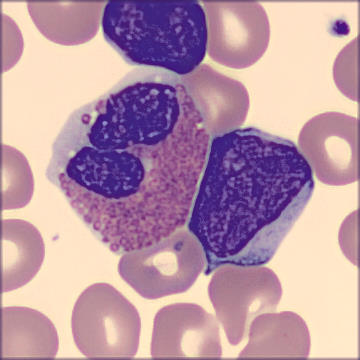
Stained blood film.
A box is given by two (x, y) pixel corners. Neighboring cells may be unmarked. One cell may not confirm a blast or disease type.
3 cells are marked: chronic lymphocytic leukemia cell (2) and eosinophil (1).
(46, 64)-(200, 237): eosinophil
(99, 1)-(210, 76): chronic lymphocytic leukemia cell
(189, 121)-(315, 271): chronic lymphocytic leukemia cell